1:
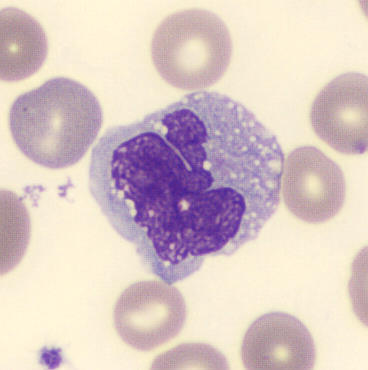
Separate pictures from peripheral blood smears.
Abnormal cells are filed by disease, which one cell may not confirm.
Monocyte.
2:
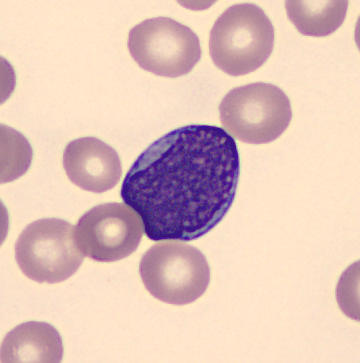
Lymphocyte.